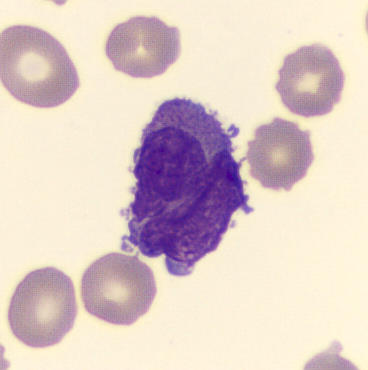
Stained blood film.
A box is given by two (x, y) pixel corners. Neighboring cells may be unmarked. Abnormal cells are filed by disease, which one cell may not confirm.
(120, 98)-(250, 276): acute promyelocytic leukemia (AML-M3) cell